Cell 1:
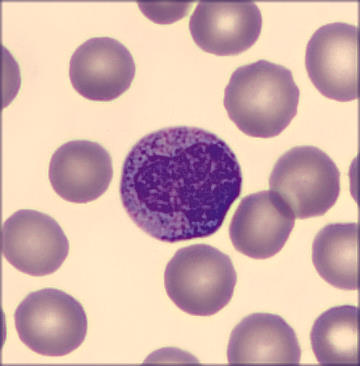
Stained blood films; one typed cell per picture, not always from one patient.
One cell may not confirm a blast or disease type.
Myelocyte.
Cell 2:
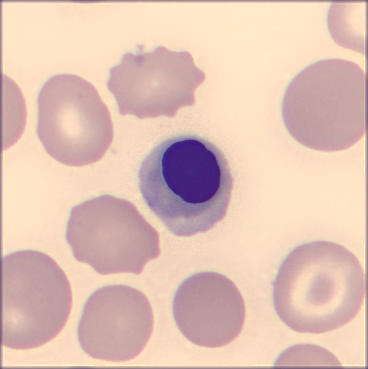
Erythroblast.
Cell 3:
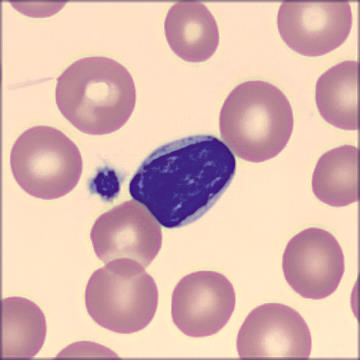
Chronic lymphocytic leukemia cell.